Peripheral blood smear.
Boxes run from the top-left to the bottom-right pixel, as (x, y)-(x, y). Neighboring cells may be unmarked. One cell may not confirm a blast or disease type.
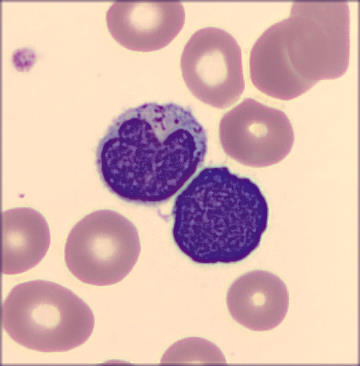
(76, 86)-(209, 190): large granular lymphocyte
(171, 165)-(268, 264): lymphoblast